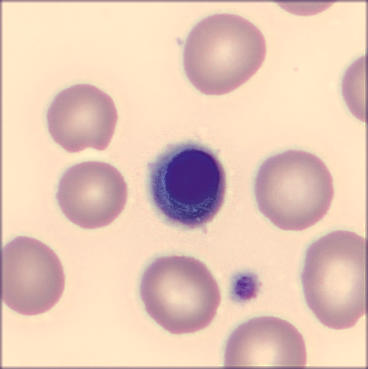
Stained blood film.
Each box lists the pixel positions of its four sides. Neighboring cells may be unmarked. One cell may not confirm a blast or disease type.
left=146, top=139, right=228, bottom=229: erythroblast